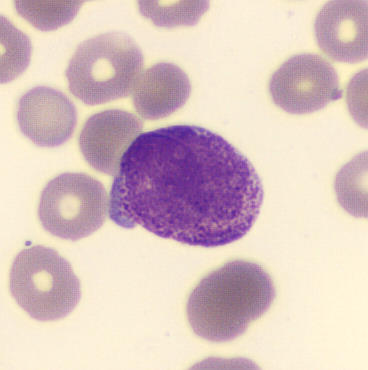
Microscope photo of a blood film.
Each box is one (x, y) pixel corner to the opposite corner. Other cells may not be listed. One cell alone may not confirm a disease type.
Acute promyelocytic leukemia (AML-M3) cell: (107, 122) to (266, 250)